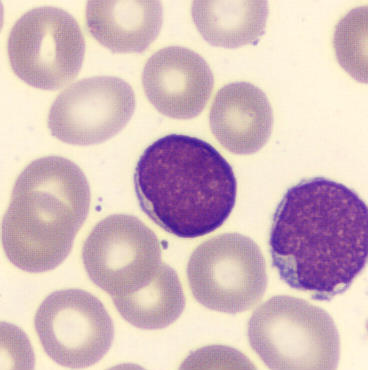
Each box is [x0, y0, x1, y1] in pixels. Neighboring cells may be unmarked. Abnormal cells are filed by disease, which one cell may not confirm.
Blood smear, cell morphology.
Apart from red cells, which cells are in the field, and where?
Mantle cell lymphoma cell: [132, 131, 239, 239]
Marginal zone lymphoma cell: [262, 165, 368, 298]